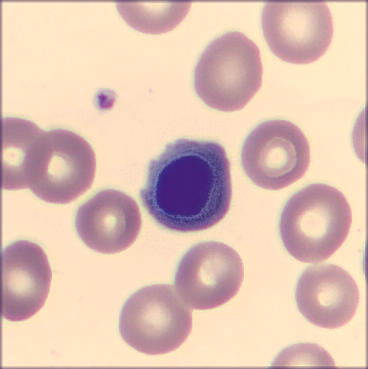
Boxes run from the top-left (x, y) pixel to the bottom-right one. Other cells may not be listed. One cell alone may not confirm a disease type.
Stained blood film.
(142, 135) to (233, 234): erythroblast